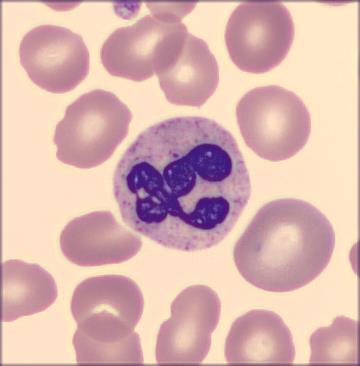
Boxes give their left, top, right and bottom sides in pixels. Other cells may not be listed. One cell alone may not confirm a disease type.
Blood smear, cell morphology.
Neutrophil: left=113, top=114, right=253, bottom=254